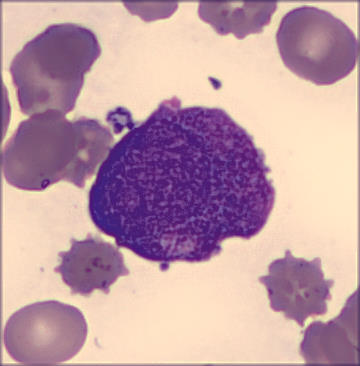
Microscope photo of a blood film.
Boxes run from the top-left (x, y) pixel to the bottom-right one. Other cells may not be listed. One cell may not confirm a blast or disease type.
(89, 97) to (276, 266): acute promyelocytic leukemia (AML-M3) cell